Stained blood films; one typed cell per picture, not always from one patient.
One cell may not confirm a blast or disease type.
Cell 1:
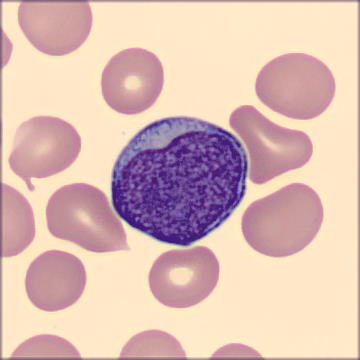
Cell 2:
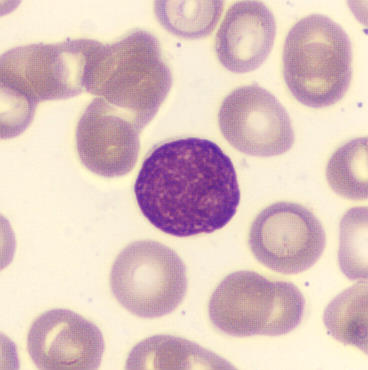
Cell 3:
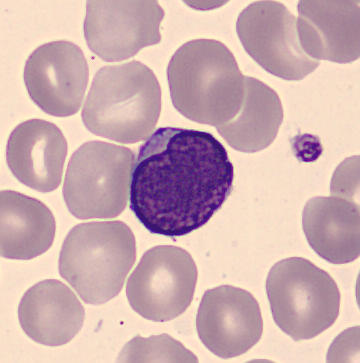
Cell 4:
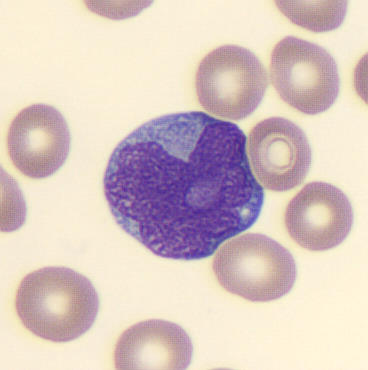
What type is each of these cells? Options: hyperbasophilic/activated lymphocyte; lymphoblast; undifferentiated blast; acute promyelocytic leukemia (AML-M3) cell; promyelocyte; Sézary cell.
Cell 1: undifferentiated blast
Cell 2: lymphoblast
Cell 3: Sézary cell
Cell 4: undifferentiated blast